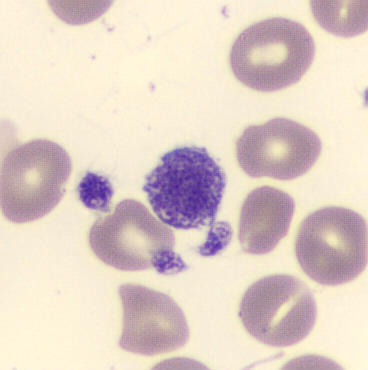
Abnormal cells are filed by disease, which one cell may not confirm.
Peripheral blood smear.
Cell type: giant platelet.